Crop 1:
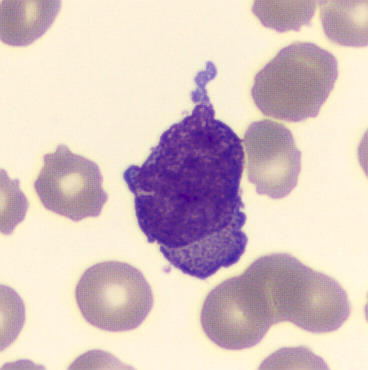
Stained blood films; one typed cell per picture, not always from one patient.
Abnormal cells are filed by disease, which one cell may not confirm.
Acute promyelocytic leukemia (AML-M3) cell.
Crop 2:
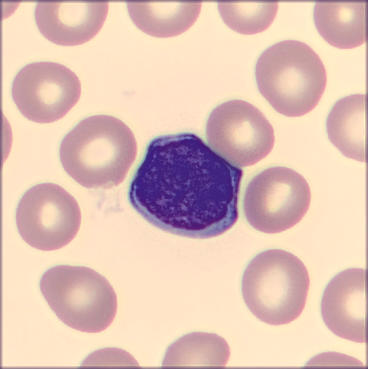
Chronic lymphocytic leukemia cell.
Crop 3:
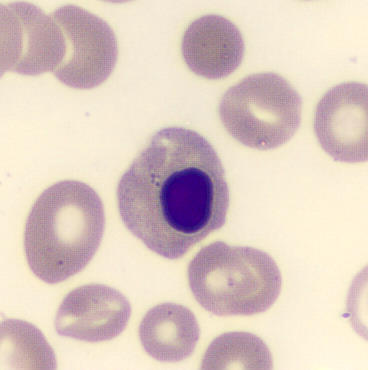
Erythroblast.
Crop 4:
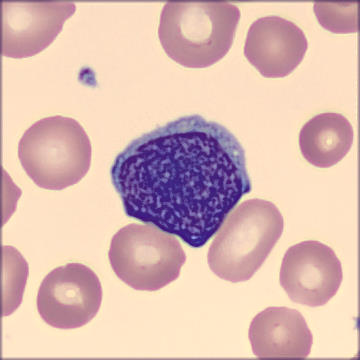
Lymphoblast.